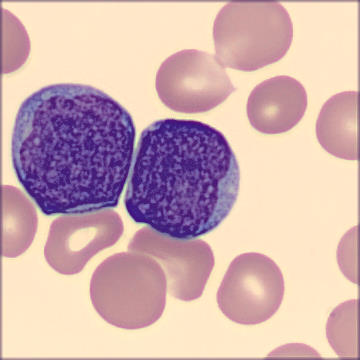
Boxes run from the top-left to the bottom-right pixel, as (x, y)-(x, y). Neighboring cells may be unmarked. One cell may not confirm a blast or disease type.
Peripheral blood smear.
Undifferentiated blast: (8, 82)-(137, 215)
Undifferentiated blast: (125, 116)-(241, 240)